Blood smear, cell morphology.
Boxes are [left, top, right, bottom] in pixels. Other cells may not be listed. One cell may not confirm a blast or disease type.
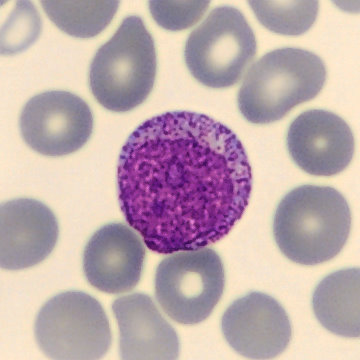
Myelocyte: [112, 107, 257, 256]